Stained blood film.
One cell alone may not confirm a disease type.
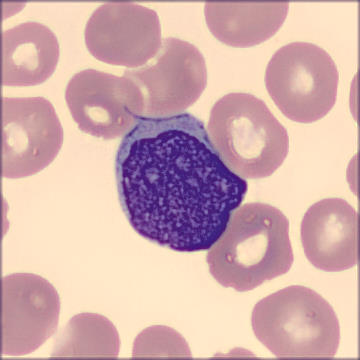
Undifferentiated blast.